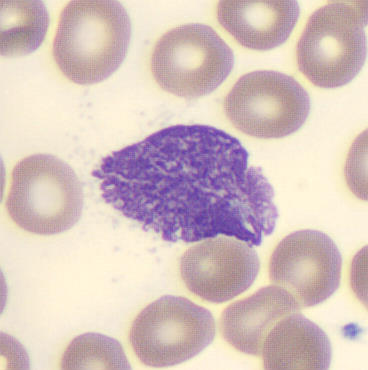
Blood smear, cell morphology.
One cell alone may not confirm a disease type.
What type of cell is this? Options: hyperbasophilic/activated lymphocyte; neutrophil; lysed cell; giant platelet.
The cell is a lysed cell.